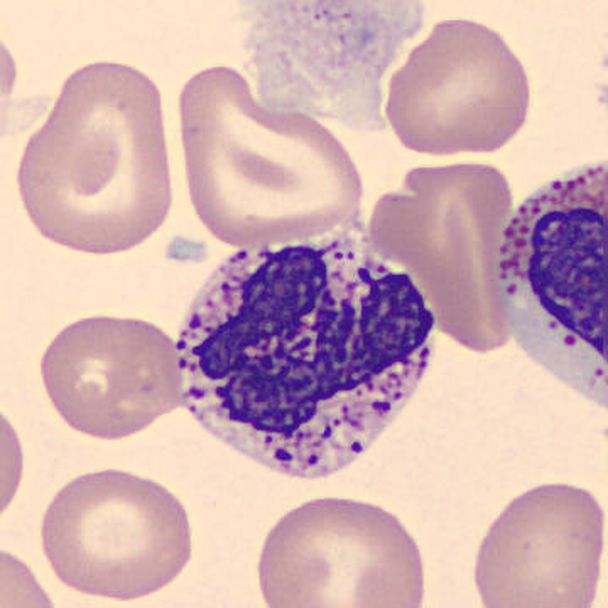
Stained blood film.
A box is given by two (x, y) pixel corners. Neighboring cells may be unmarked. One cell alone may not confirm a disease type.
(169, 224)-(435, 481): basophil